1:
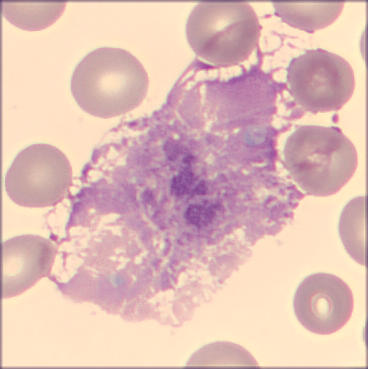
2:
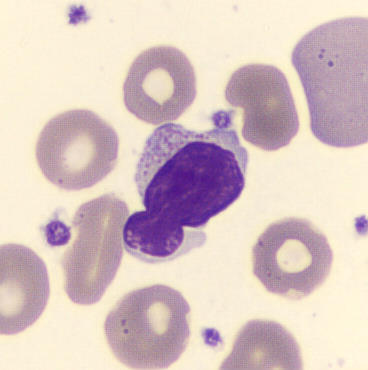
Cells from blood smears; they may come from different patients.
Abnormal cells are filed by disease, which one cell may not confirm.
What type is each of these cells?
1: lysed cell
2: large granular lymphocyte